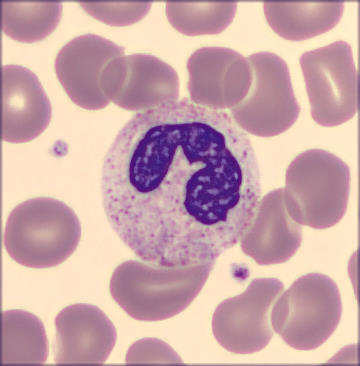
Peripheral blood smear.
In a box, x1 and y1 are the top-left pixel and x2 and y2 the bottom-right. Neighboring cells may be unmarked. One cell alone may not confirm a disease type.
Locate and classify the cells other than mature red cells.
Neutrophil: x1=98 y1=98 x2=260 y2=269